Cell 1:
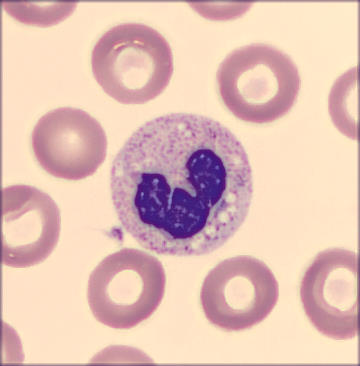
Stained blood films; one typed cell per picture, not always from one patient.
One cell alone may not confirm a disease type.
Neutrophil.
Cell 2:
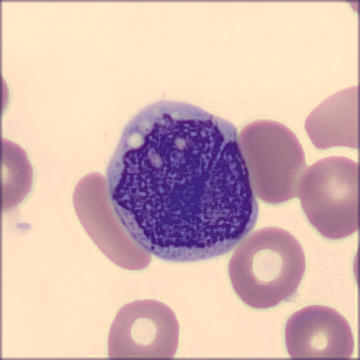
Acute promyelocytic leukemia (AML-M3) cell.
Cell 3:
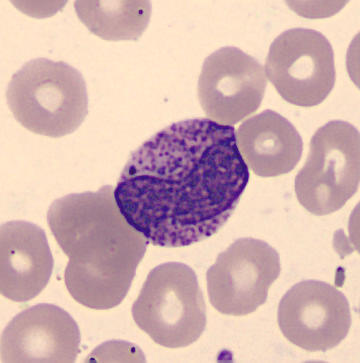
Metamyelocyte.